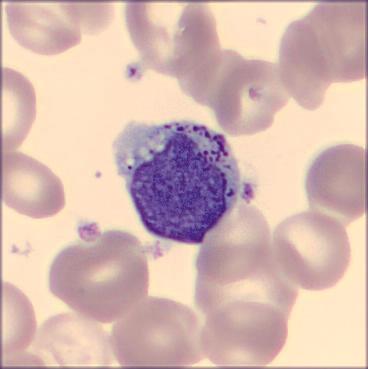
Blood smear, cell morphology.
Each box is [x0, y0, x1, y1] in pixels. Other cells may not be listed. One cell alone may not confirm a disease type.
[114, 116, 240, 245]: large granular lymphocyte